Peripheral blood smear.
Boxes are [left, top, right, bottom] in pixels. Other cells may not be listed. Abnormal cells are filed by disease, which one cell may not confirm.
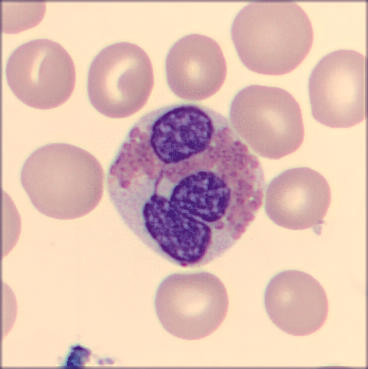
[105, 103, 263, 269]: eosinophil